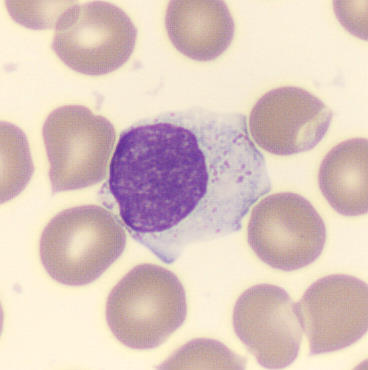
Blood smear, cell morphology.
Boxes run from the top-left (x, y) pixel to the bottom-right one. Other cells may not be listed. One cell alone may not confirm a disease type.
Large granular lymphocyte: (105, 103) to (269, 263)